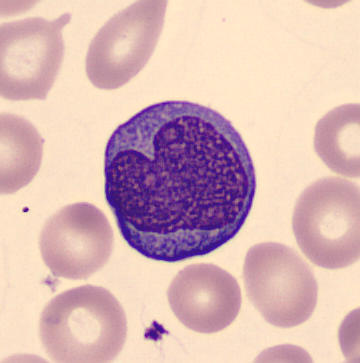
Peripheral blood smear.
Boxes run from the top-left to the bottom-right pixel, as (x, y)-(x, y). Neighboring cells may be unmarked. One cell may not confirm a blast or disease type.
Myeloblast: (101, 97)-(257, 264)